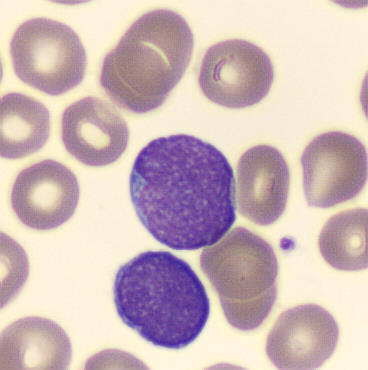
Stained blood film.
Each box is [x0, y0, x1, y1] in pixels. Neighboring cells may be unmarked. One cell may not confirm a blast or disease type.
[109, 247, 211, 350]: undifferentiated blast
[126, 131, 238, 251]: undifferentiated blast